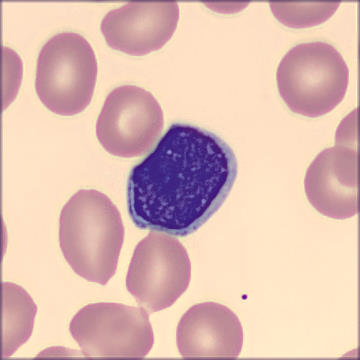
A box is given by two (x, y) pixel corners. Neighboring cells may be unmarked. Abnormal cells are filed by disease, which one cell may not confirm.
Blood smear, cell morphology.
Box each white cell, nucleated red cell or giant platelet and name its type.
Chronic lymphocytic leukemia cell: (126, 121)-(238, 236)